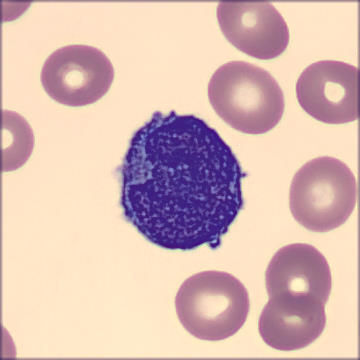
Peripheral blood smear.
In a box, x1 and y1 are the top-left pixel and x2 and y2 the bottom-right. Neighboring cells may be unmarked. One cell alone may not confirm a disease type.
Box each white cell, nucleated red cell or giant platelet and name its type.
Acute promyelocytic leukemia (AML-M3) cell: x1=115 y1=109 x2=248 y2=253